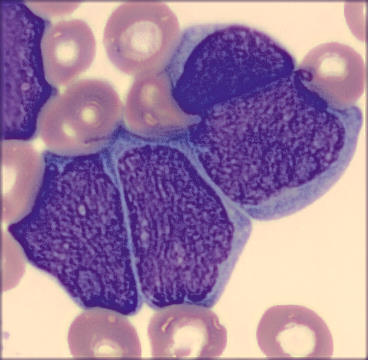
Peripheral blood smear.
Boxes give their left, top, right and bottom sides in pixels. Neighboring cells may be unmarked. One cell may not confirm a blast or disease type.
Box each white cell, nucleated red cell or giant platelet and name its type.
5 cells are marked: undifferentiated blast (5).
Undifferentiated blast: left=0, top=0, right=57, bottom=147
Undifferentiated blast: left=23, top=169, right=130, bottom=297
Undifferentiated blast: left=110, top=103, right=246, bottom=317
Undifferentiated blast: left=162, top=0, right=315, bottom=89
Undifferentiated blast: left=188, top=71, right=357, bottom=211